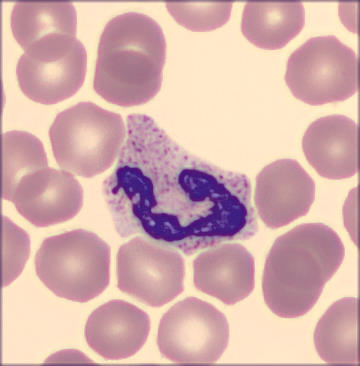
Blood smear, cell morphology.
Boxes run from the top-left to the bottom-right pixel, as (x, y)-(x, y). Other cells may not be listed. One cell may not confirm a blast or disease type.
(101, 115)-(255, 257): neutrophil